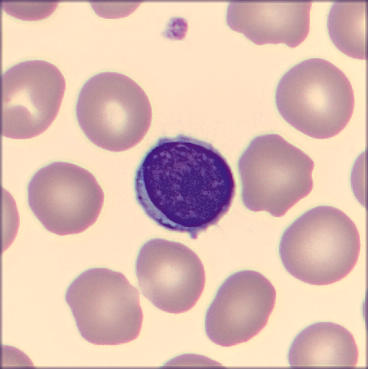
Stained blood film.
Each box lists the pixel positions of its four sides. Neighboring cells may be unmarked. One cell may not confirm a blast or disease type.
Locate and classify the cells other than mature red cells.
Lymphocyte: left=133, top=133, right=235, bottom=236